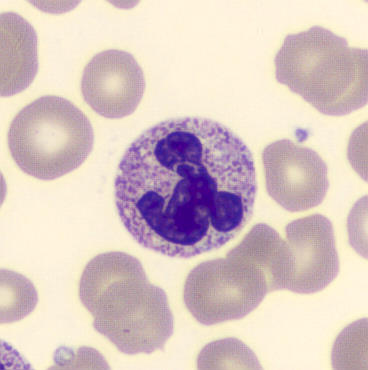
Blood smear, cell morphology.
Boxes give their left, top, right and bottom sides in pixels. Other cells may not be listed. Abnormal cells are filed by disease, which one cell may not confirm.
left=0, top=332, right=41, bottom=369: neutrophil
left=111, top=113, right=258, bottom=262: neutrophil